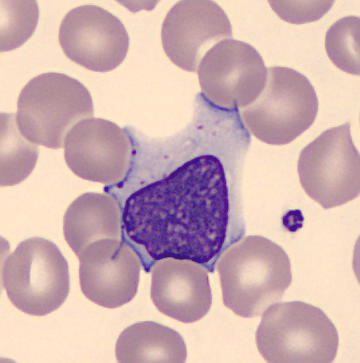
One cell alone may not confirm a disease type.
Microscope photo of a blood film.
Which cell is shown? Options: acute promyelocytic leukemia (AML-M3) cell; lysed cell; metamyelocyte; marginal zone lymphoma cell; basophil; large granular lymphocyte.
Large granular lymphocyte.